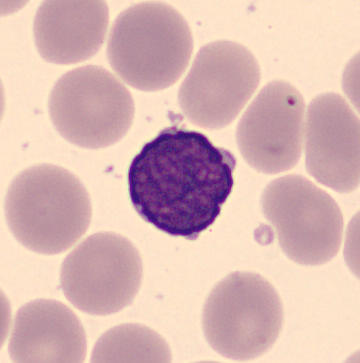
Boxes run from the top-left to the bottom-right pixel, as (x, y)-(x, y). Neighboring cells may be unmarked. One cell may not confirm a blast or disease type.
Blood smear, cell morphology.
(125, 125)-(236, 238): Sézary cell